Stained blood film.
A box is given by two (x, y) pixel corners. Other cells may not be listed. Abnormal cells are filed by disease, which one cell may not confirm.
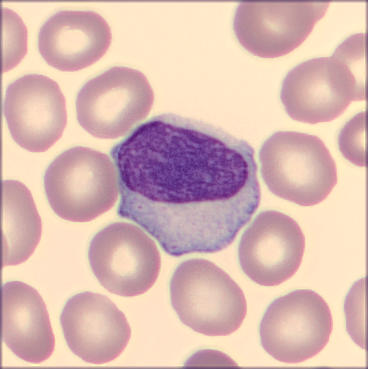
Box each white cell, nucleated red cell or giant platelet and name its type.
Hyperbasophilic/activated lymphocyte: (109, 111)-(261, 258)